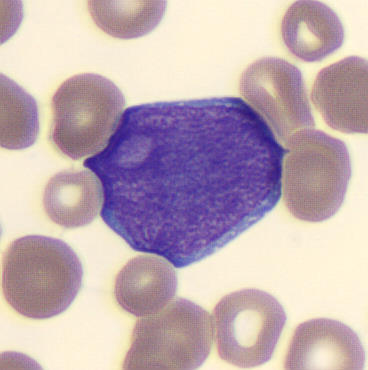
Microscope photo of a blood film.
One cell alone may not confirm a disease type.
The cell is an undifferentiated blast.